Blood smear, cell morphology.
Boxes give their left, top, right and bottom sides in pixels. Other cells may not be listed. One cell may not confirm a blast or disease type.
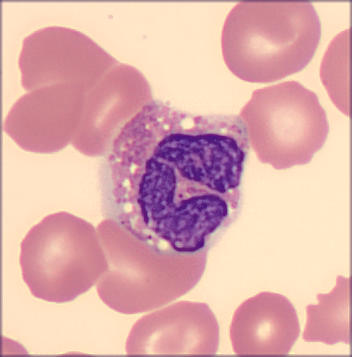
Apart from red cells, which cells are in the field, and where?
Eosinophil: left=94, top=95, right=248, bottom=306